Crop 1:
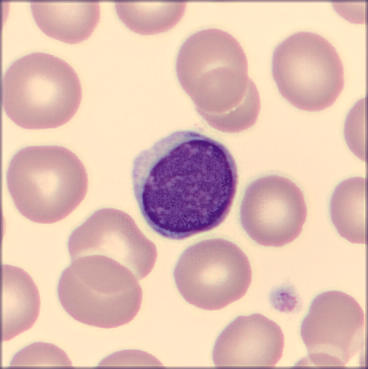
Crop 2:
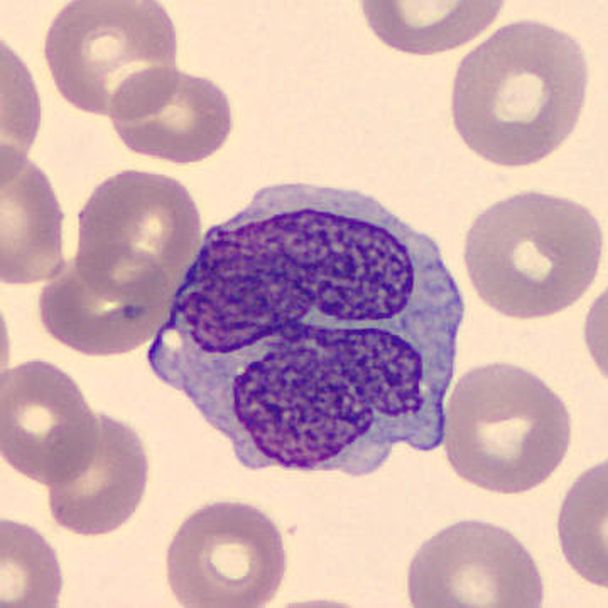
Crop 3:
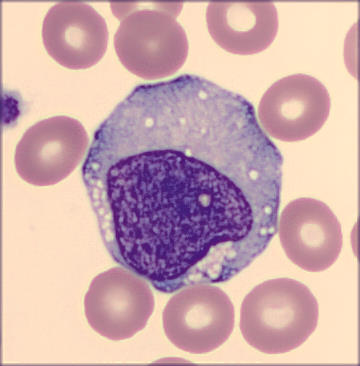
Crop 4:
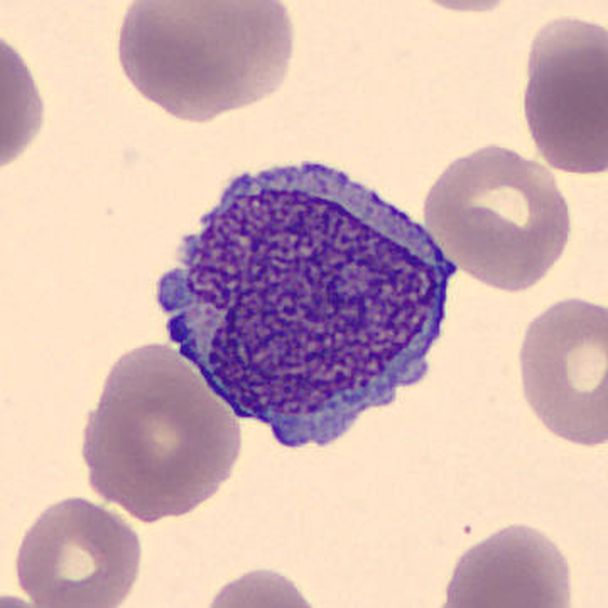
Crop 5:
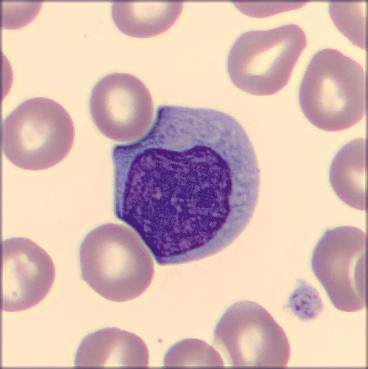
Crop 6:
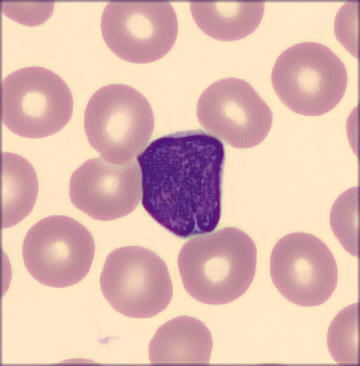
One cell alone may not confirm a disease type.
Cells from blood smears; they may come from different patients.
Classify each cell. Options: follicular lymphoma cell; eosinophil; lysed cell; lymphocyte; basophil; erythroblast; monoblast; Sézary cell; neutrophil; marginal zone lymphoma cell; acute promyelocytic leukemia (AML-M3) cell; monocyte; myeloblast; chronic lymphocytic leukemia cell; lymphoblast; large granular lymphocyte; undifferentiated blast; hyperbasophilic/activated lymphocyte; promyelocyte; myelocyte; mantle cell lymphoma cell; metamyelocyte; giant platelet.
Crop 1: lymphocyte
Crop 2: monocyte
Crop 3: hyperbasophilic/activated lymphocyte
Crop 4: myeloblast
Crop 5: hyperbasophilic/activated lymphocyte
Crop 6: follicular lymphoma cell